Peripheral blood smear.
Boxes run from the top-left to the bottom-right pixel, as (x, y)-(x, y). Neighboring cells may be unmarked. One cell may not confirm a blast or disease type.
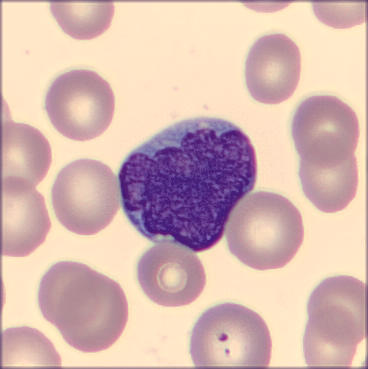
Lymphoblast: (115, 115)-(259, 252)